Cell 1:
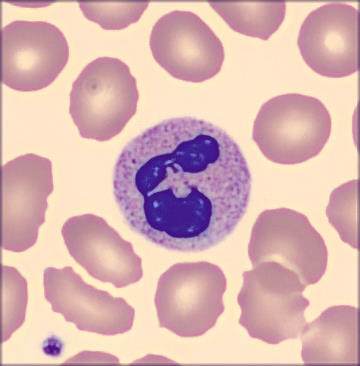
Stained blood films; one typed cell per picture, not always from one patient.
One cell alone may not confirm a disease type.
Neutrophil.
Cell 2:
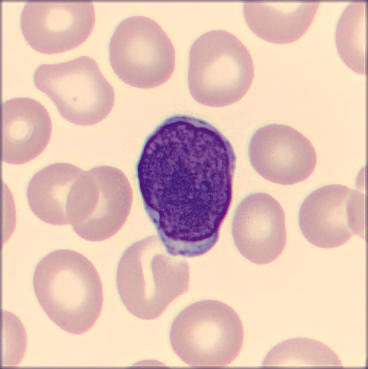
Sézary cell.
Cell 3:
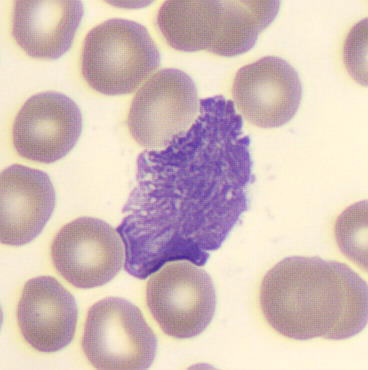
Lysed cell.